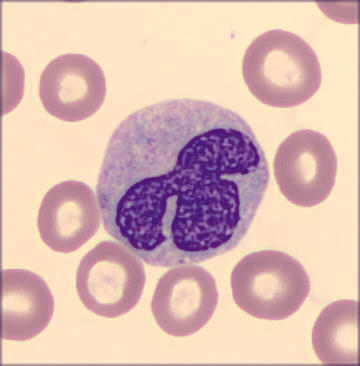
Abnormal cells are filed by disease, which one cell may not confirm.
Peripheral blood smear.
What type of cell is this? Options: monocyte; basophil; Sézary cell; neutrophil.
The cell is a monocyte.